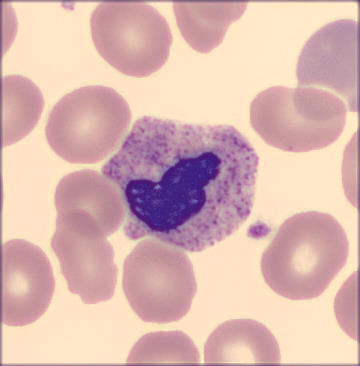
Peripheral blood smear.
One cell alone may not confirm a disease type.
Neutrophil.